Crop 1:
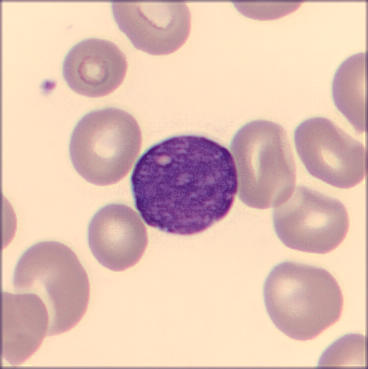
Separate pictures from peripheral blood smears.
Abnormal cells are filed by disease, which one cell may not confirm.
Lymphoblast.
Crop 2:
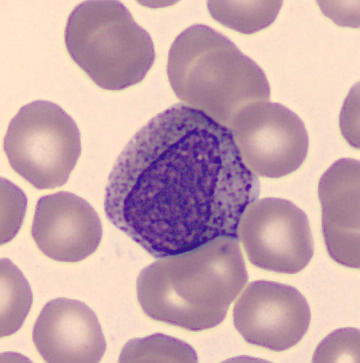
Myelocyte.
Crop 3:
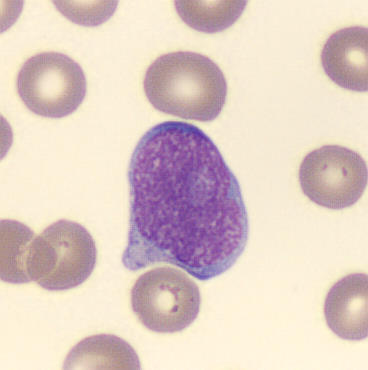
Undifferentiated blast.
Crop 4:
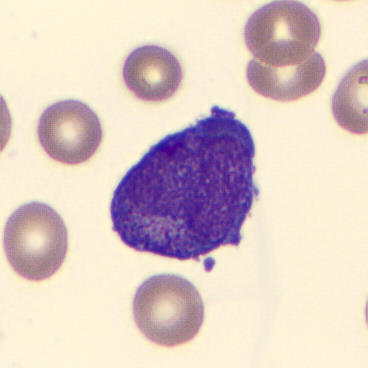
Acute promyelocytic leukemia (AML-M3) cell.
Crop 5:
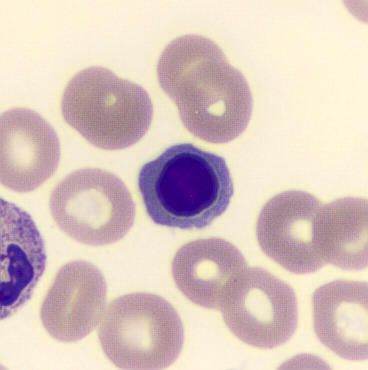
Erythroblast.
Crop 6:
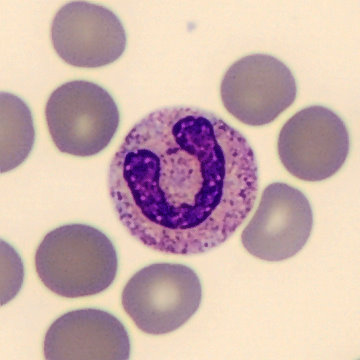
Neutrophil.
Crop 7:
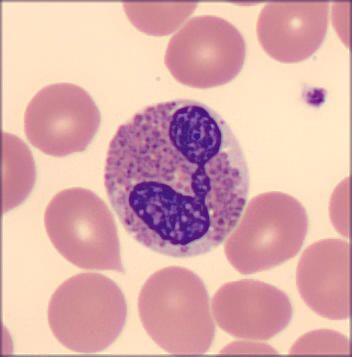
Eosinophil.
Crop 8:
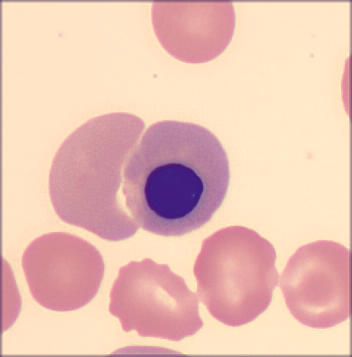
Erythroblast.